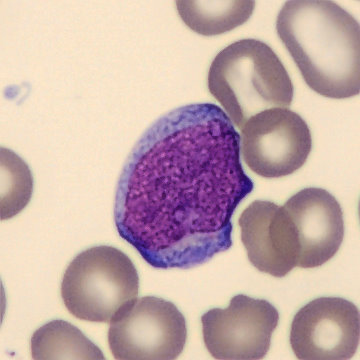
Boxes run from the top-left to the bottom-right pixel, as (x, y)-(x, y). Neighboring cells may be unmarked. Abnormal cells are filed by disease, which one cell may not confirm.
Blood smear, cell morphology.
Undifferentiated blast: (110, 101)-(253, 271)